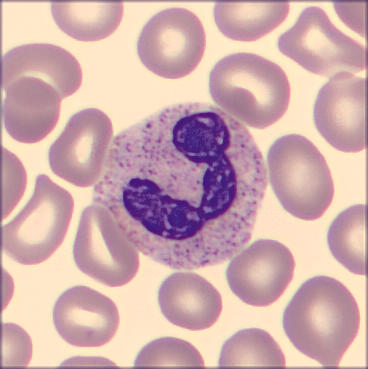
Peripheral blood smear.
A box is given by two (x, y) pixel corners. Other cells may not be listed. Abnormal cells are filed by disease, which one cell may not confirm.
Neutrophil: (95, 99)-(268, 272)